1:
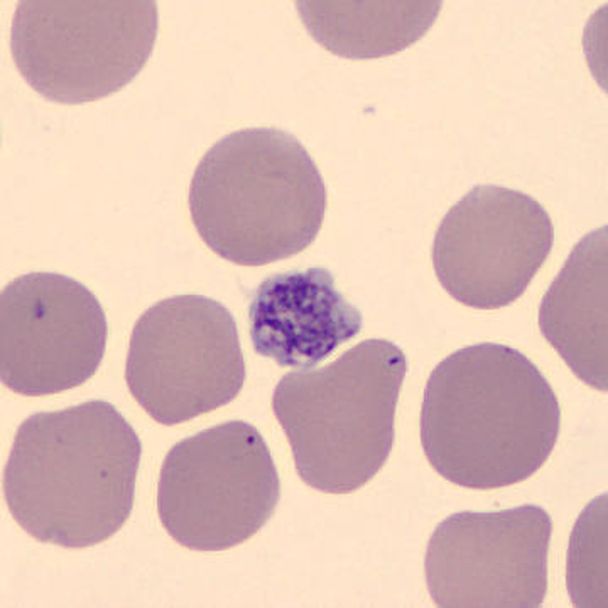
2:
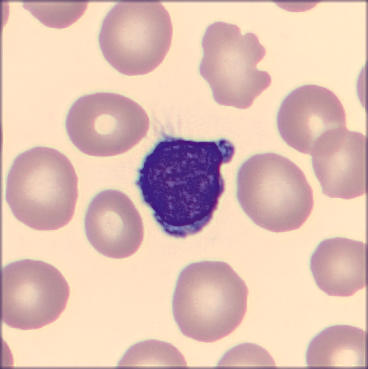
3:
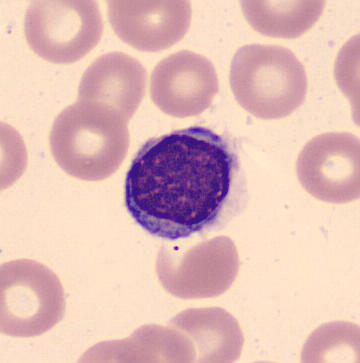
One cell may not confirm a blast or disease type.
Separate pictures from peripheral blood smears.
1: giant platelet
2: lymphocyte
3: marginal zone lymphoma cell